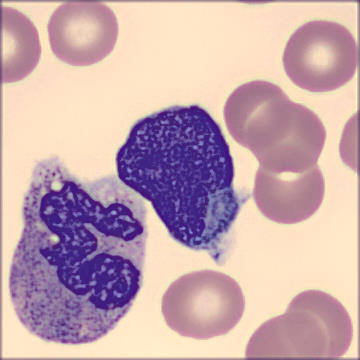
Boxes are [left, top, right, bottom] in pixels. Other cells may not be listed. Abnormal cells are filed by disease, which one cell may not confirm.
Peripheral blood smear.
[115, 99, 239, 256]: myeloblast